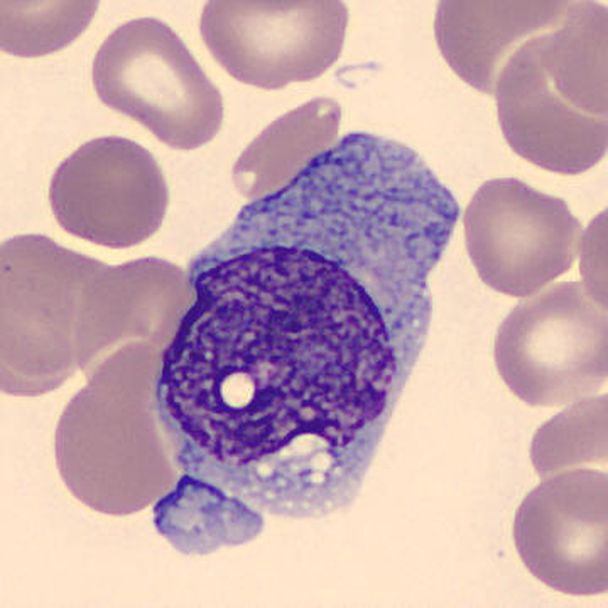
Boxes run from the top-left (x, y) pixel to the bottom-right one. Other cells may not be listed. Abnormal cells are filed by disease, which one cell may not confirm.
Stained blood film.
Monoblast: (156, 128) to (450, 526)